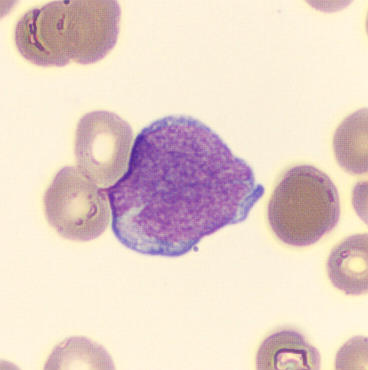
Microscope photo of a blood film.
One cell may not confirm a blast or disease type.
Classified as an acute promyelocytic leukemia (AML-M3) cell.